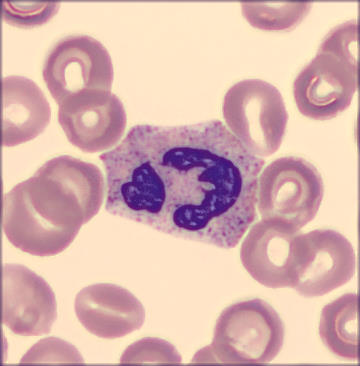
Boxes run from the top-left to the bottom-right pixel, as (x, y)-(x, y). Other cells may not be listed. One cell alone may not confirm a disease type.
Blood smear, cell morphology.
Neutrophil: (100, 118)-(261, 249)